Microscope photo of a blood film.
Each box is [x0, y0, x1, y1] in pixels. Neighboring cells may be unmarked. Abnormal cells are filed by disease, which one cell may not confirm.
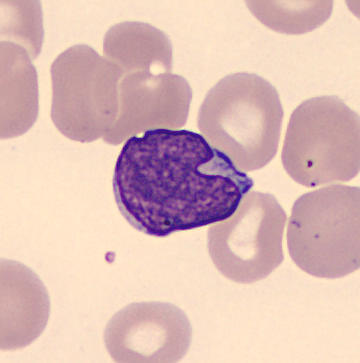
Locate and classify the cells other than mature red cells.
Lymphocyte: [109, 126, 252, 237]